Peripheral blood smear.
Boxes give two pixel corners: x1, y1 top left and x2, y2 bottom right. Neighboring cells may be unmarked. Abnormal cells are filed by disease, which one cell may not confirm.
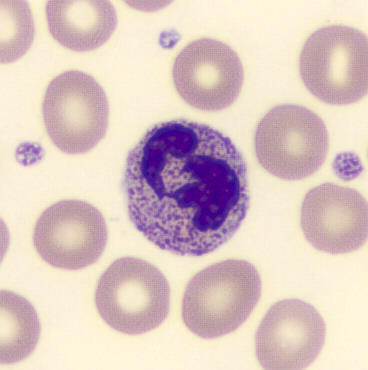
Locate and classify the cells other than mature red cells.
Neutrophil: x1=121 y1=116 x2=253 y2=260